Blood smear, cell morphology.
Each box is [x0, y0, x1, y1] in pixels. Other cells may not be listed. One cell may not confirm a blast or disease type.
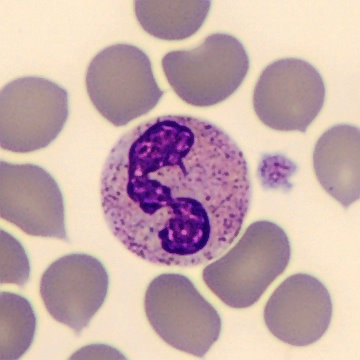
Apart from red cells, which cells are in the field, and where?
Neutrophil: [95, 113, 253, 269]